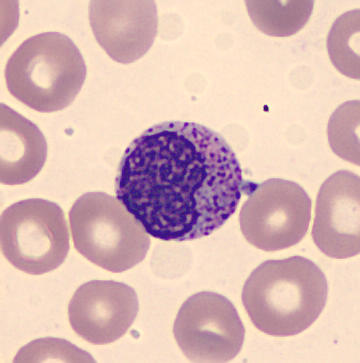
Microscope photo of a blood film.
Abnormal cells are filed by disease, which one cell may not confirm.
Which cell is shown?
Metamyelocyte.